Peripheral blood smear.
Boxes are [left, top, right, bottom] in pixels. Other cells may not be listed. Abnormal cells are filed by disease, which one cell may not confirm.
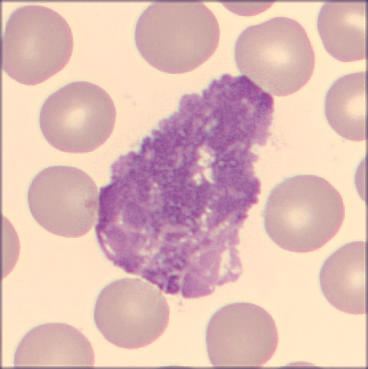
Lysed cell: [94, 73, 266, 303]